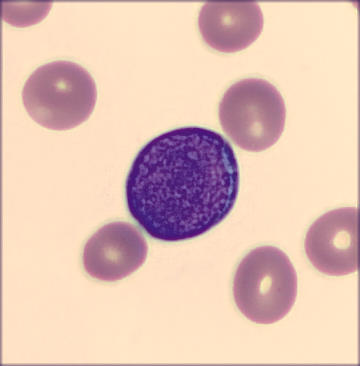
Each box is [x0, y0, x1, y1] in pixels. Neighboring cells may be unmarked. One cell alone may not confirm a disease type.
Stained blood film.
Lymphoblast: [123, 123, 240, 242]